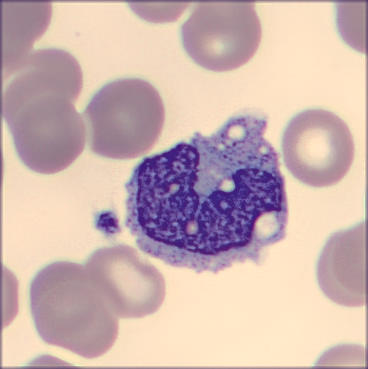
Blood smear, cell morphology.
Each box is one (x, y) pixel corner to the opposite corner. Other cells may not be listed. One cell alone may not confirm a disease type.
Monocyte: (123, 109) to (290, 277)